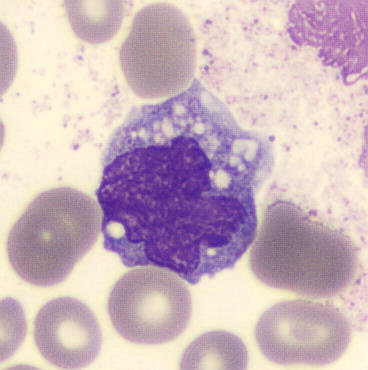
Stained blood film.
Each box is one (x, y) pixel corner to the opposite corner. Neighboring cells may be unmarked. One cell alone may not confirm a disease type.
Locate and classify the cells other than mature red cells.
Monocyte: (92, 85) to (267, 290)